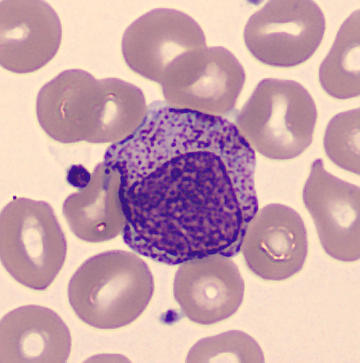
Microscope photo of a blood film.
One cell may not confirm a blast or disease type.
Classified as a myelocyte.